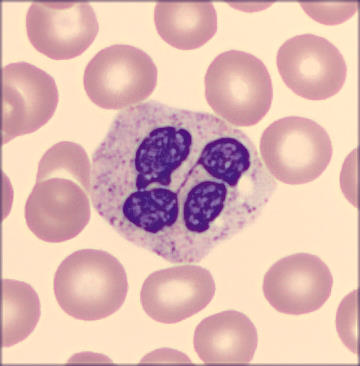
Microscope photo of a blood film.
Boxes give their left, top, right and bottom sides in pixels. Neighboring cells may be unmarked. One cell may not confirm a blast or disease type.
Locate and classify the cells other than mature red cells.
Neutrophil: left=90, top=97, right=275, bottom=266